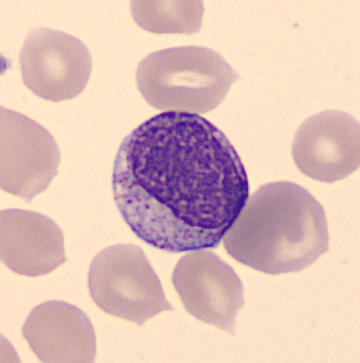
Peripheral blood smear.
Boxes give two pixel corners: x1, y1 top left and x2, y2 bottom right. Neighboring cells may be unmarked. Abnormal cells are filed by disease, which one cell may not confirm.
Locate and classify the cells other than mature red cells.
Myelocyte: x1=110 y1=106 x2=248 y2=255